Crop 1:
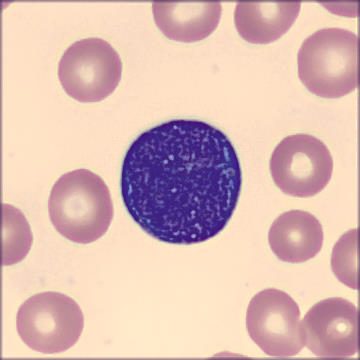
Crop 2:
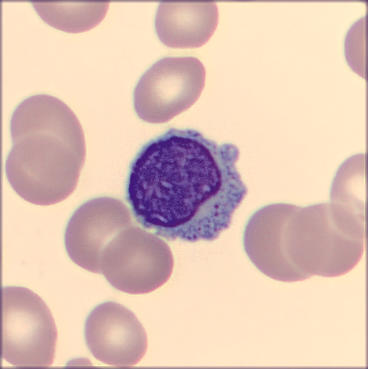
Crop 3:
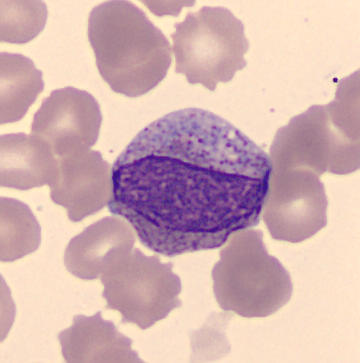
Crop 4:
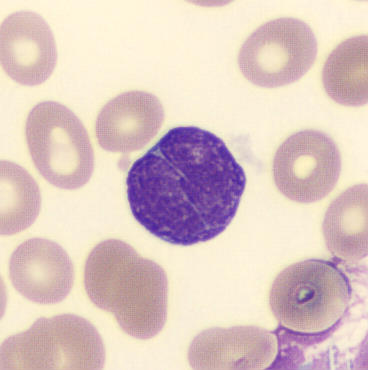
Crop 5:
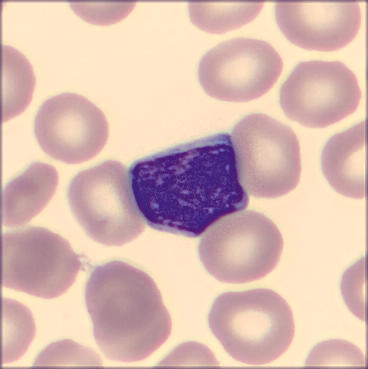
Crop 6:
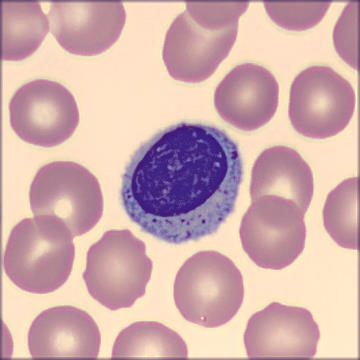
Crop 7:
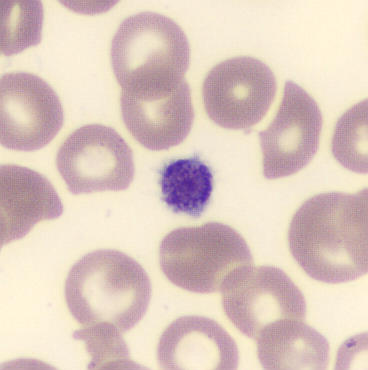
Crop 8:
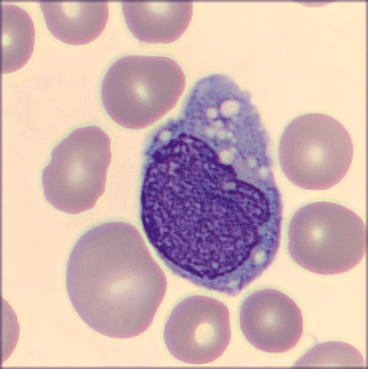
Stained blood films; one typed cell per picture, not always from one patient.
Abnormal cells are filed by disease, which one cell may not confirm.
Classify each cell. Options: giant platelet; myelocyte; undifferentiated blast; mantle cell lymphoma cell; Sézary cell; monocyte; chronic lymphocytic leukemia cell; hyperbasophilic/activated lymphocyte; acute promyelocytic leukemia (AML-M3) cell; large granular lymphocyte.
Crop 1: acute promyelocytic leukemia (AML-M3) cell
Crop 2: large granular lymphocyte
Crop 3: myelocyte
Crop 4: mantle cell lymphoma cell
Crop 5: chronic lymphocytic leukemia cell
Crop 6: large granular lymphocyte
Crop 7: giant platelet
Crop 8: monocyte